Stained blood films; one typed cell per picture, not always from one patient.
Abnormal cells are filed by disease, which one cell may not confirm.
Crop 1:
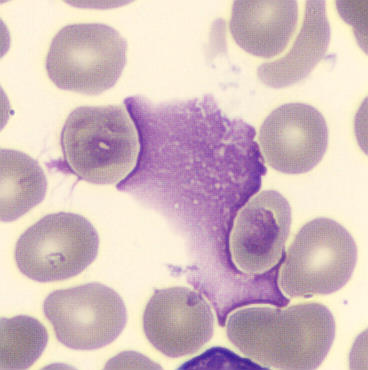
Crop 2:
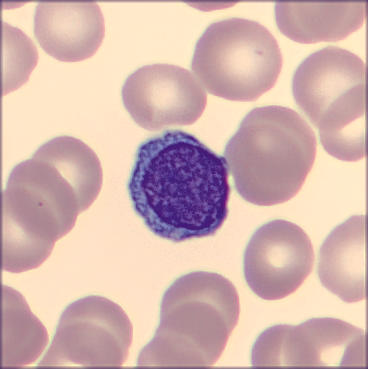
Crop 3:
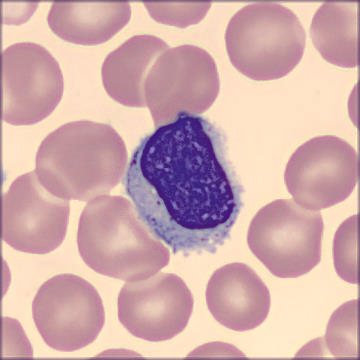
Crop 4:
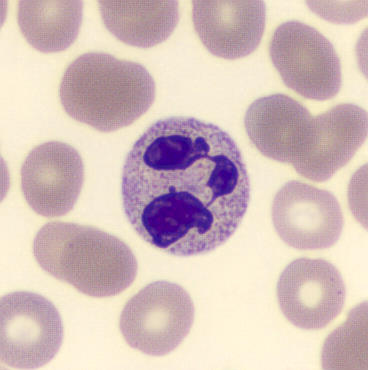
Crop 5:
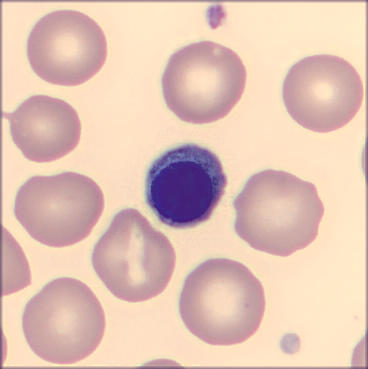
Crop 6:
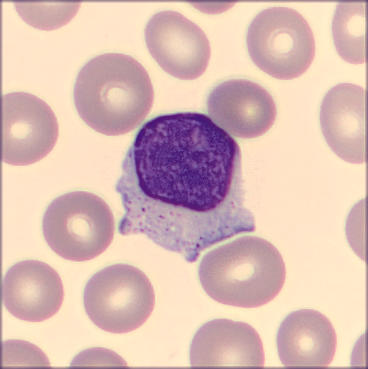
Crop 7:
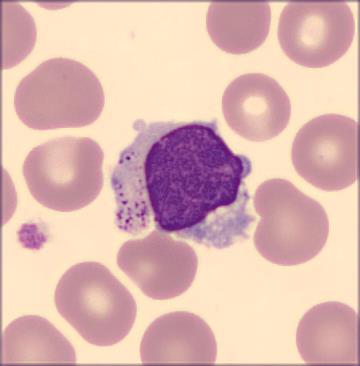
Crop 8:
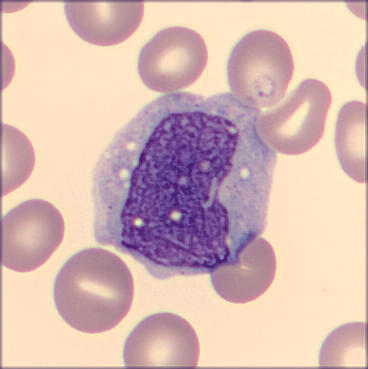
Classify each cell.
Crop 1: lysed cell
Crop 2: lymphocyte
Crop 3: large granular lymphocyte
Crop 4: neutrophil
Crop 5: erythroblast
Crop 6: large granular lymphocyte
Crop 7: large granular lymphocyte
Crop 8: monocyte